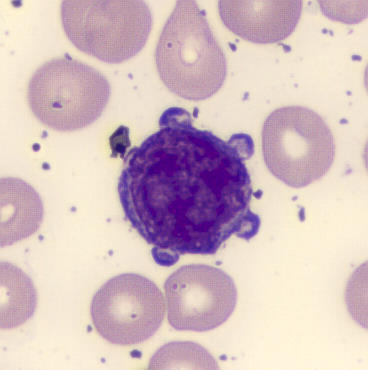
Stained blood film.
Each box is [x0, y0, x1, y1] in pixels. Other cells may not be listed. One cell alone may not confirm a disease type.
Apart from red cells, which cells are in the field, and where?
Lymphoblast: [115, 108, 260, 263]